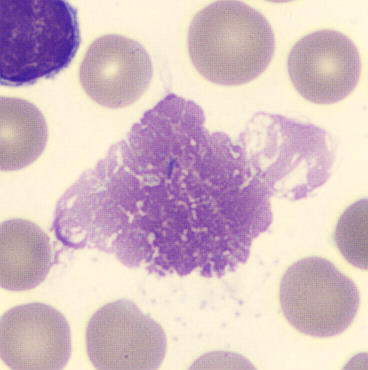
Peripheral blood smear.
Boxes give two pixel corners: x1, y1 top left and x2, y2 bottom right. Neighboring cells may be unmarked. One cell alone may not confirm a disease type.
Lysed cell: x1=51 y1=93 x2=270 y2=282